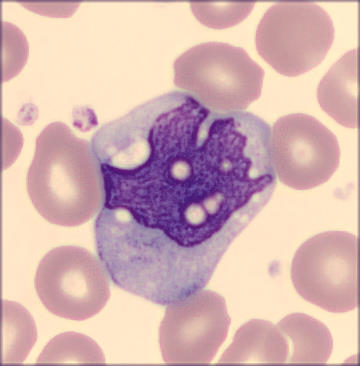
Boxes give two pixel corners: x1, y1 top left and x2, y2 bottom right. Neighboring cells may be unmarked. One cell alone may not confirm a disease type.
Microscope photo of a blood film.
x1=90 y1=87 x2=274 y2=306: monocyte